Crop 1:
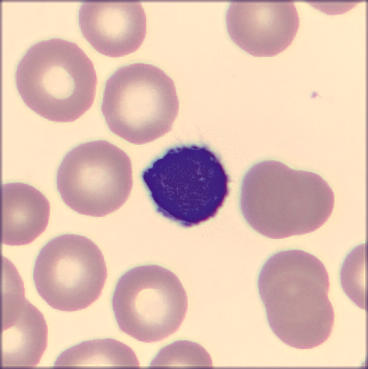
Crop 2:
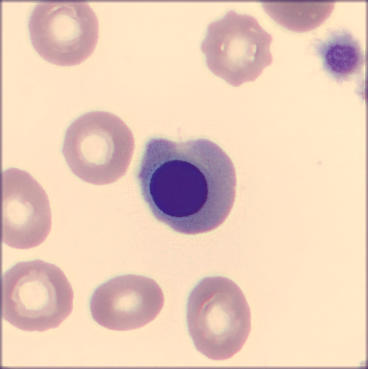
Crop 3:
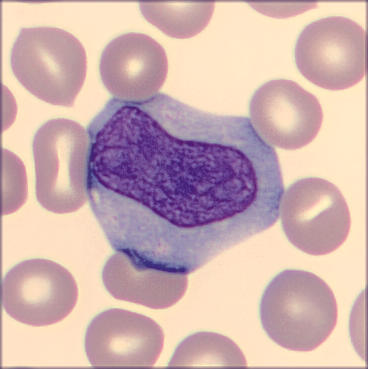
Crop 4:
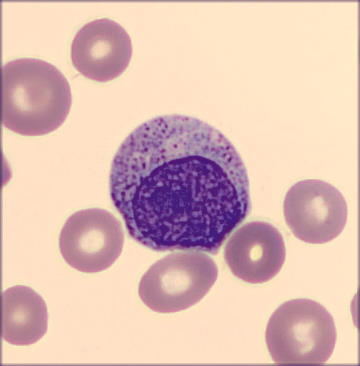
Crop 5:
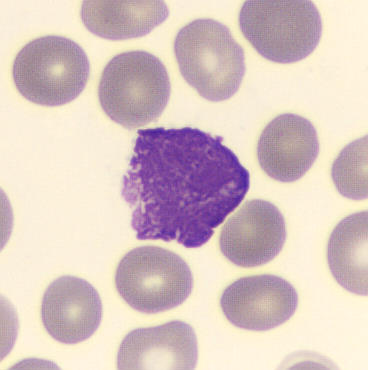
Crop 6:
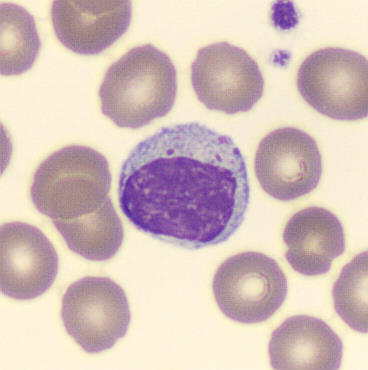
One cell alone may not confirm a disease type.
Cells from blood smears; they may come from different patients.
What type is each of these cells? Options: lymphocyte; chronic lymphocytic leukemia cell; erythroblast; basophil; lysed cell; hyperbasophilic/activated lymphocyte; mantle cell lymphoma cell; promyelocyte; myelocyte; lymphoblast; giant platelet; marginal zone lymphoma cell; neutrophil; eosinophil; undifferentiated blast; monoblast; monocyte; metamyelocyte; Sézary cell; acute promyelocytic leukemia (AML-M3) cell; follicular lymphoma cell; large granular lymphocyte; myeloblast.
Crop 1: chronic lymphocytic leukemia cell
Crop 2: erythroblast
Crop 3: hyperbasophilic/activated lymphocyte
Crop 4: myelocyte
Crop 5: lysed cell
Crop 6: large granular lymphocyte